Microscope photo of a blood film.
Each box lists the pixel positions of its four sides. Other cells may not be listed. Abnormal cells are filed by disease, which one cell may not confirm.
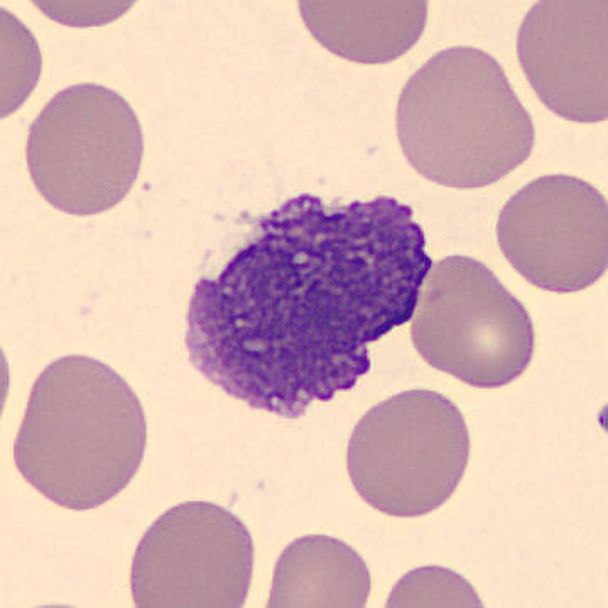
Lysed cell: left=183, top=191, right=433, bottom=422